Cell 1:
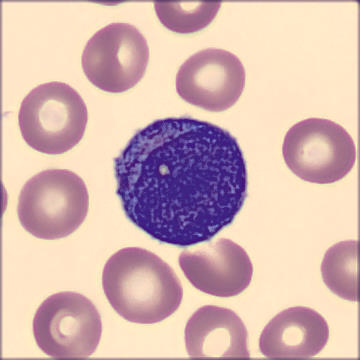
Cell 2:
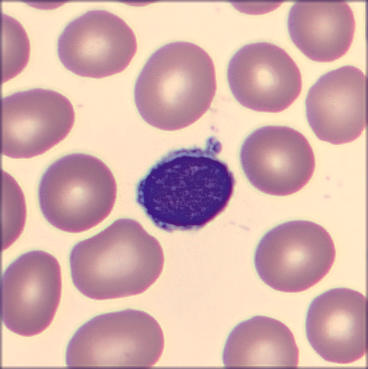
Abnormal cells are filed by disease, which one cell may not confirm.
Separate pictures from peripheral blood smears.
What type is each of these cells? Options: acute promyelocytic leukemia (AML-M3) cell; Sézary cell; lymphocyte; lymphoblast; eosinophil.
Cell 1: acute promyelocytic leukemia (AML-M3) cell
Cell 2: lymphocyte